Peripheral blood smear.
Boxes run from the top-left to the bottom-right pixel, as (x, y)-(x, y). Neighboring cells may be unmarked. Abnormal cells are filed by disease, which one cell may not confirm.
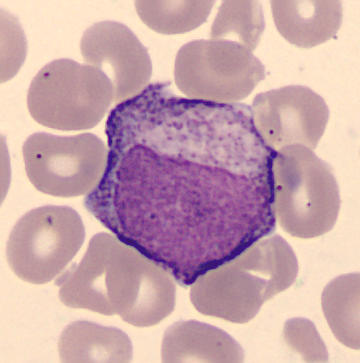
Promyelocyte: (86, 78)-(277, 288)